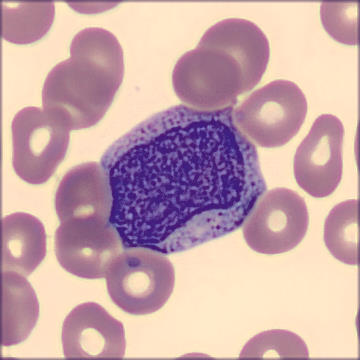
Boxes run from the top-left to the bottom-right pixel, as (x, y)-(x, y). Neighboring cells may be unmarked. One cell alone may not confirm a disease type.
Peripheral blood smear.
Acute promyelocytic leukemia (AML-M3) cell: (100, 101)-(266, 255)